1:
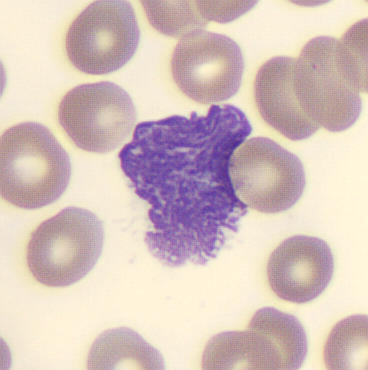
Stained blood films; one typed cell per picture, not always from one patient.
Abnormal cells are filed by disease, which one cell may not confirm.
Lysed cell.
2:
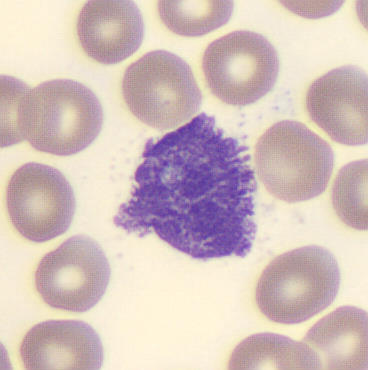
Lysed cell.
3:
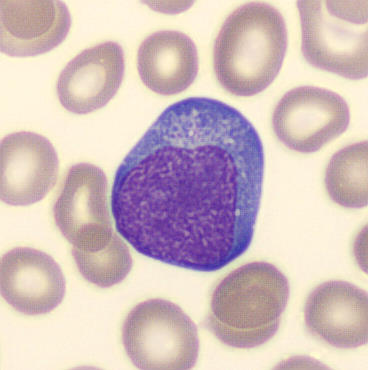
Hyperbasophilic/activated lymphocyte.
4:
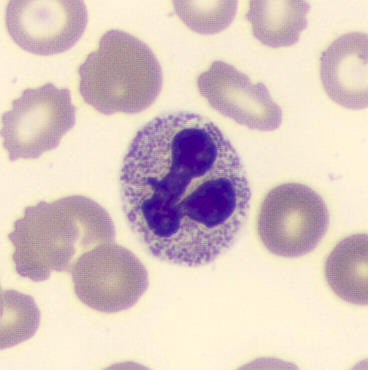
Neutrophil.
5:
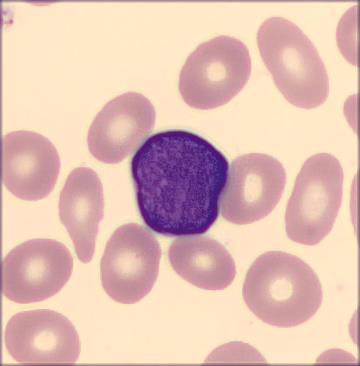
Lymphoblast.
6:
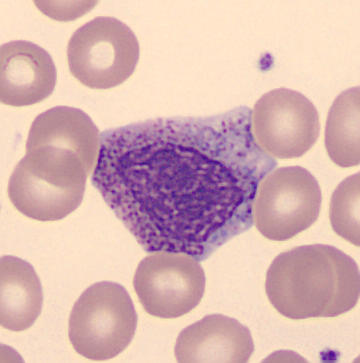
Myelocyte.
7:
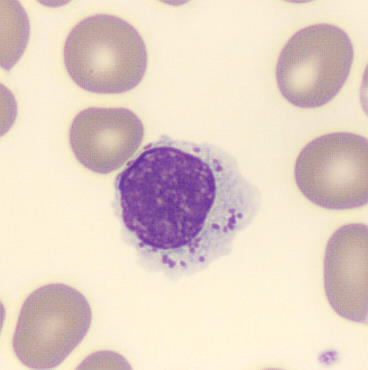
Large granular lymphocyte.
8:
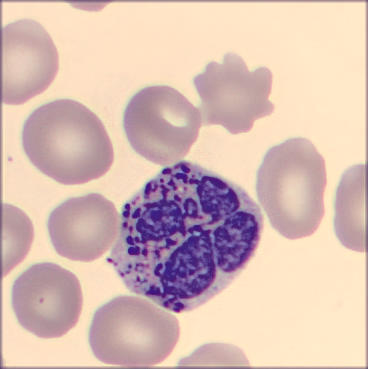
Basophil.